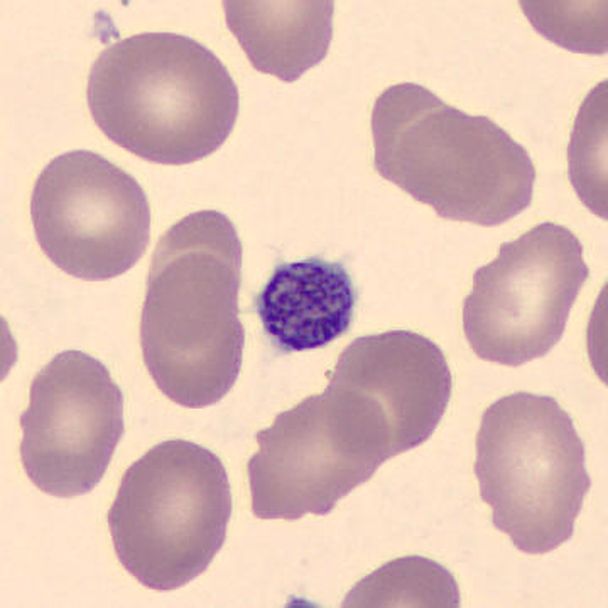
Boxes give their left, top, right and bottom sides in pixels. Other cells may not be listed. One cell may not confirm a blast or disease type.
Blood smear, cell morphology.
left=241, top=244, right=385, bottom=360: giant platelet